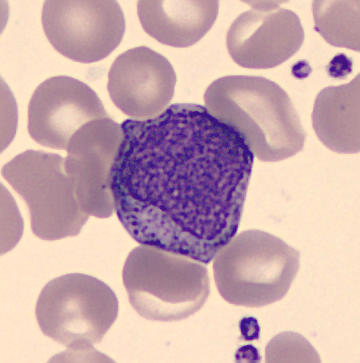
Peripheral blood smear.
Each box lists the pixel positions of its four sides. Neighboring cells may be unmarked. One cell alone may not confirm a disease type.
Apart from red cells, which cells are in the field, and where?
Myelocyte: left=95, top=86, right=239, bottom=247